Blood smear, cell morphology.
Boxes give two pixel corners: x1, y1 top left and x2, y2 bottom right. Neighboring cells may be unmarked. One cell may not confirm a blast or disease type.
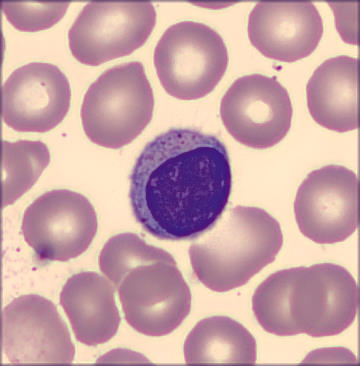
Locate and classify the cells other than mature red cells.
Large granular lymphocyte: x1=127 y1=125 x2=233 y2=240